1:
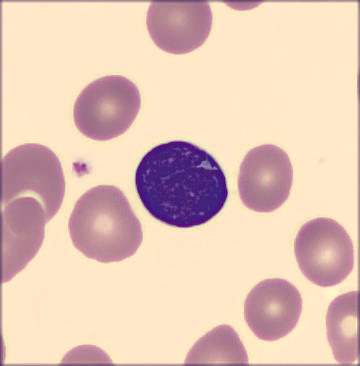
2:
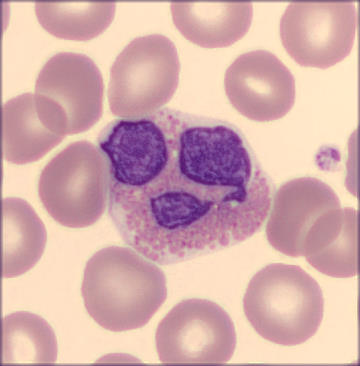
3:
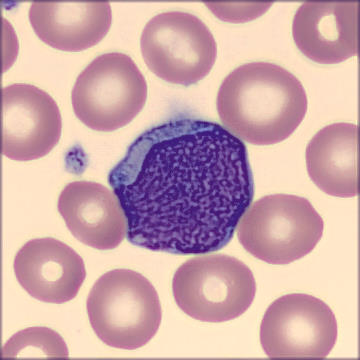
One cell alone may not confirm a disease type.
Cells from blood smears; they may come from different patients.
1: follicular lymphoma cell
2: eosinophil
3: undifferentiated blast